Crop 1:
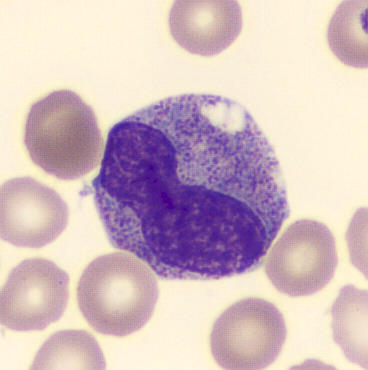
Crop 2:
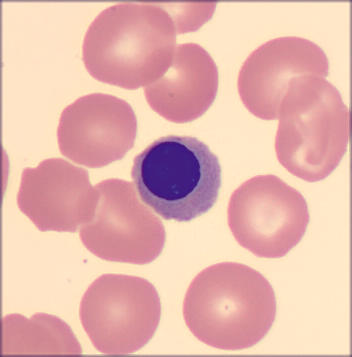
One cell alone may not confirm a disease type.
Stained blood films; one typed cell per picture, not always from one patient.
Crop 1: metamyelocyte
Crop 2: erythroblast